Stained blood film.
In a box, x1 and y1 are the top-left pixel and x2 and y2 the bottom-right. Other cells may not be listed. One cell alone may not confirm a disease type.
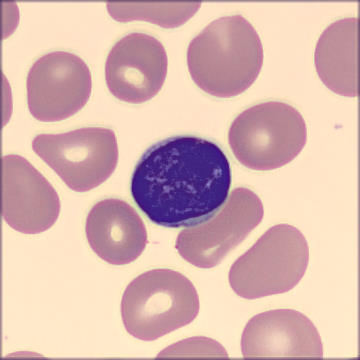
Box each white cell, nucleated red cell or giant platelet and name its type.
Chronic lymphocytic leukemia cell: x1=129 y1=132 x2=231 y2=227